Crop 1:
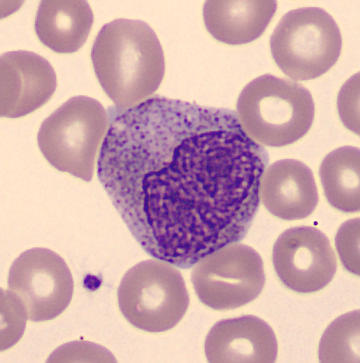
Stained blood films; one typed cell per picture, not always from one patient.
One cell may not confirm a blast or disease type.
Myelocyte.
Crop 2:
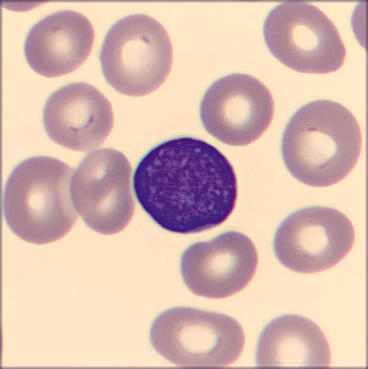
Lymphoblast.
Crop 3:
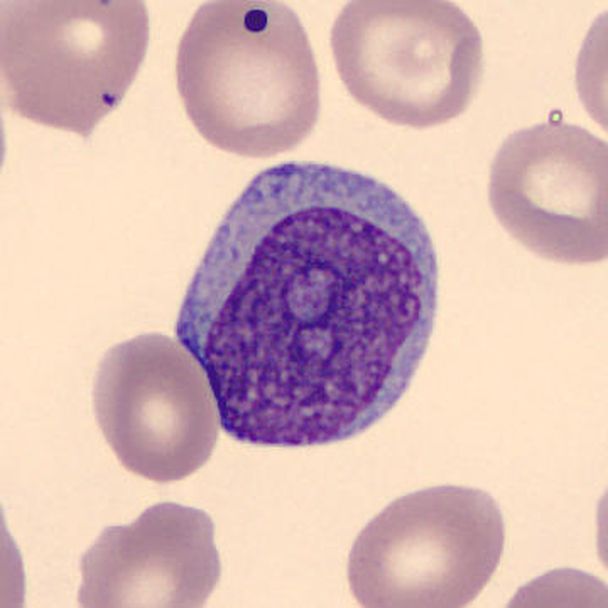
Myeloblast.
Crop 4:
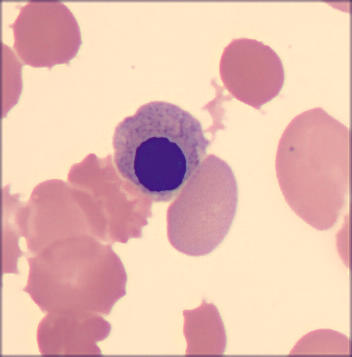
Erythroblast.